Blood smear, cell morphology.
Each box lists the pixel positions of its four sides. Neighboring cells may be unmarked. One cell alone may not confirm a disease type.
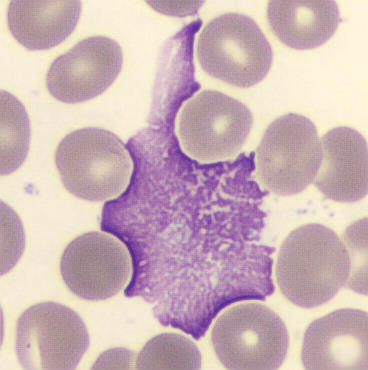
left=98, top=125, right=276, bottom=341: lysed cell